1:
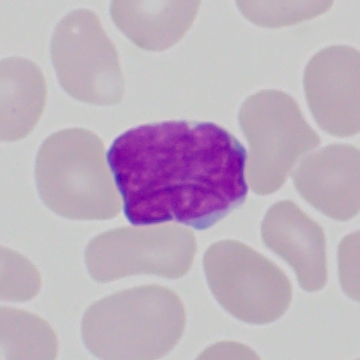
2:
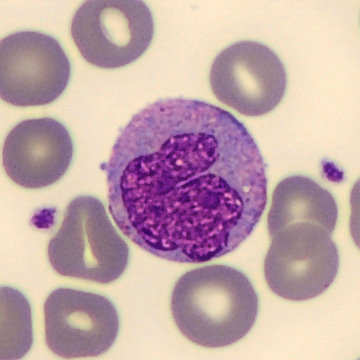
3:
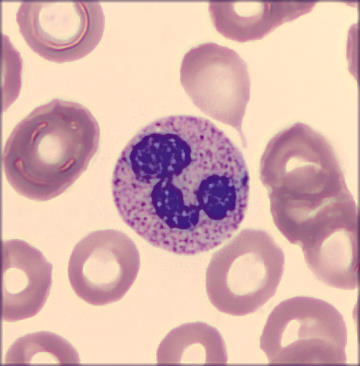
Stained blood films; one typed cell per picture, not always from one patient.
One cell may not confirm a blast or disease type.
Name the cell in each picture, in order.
1: follicular lymphoma cell
2: monocyte
3: neutrophil